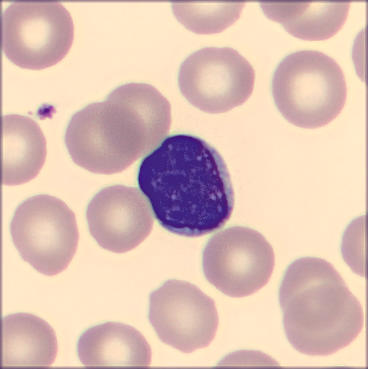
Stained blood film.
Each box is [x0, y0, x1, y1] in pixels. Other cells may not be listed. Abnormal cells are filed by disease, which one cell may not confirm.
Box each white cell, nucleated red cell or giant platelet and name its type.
Chronic lymphocytic leukemia cell: [136, 131, 234, 238]